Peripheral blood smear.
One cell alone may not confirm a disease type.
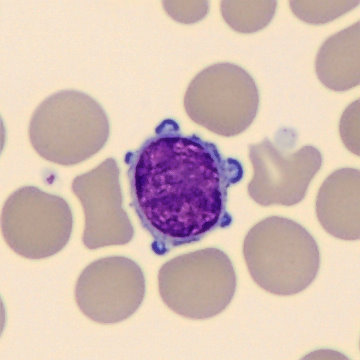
Chronic lymphocytic leukemia cell.